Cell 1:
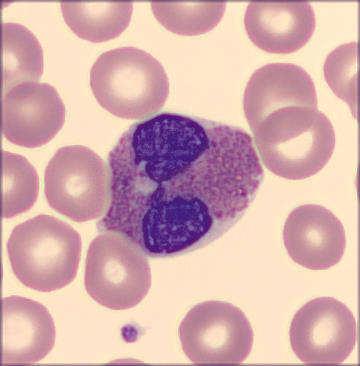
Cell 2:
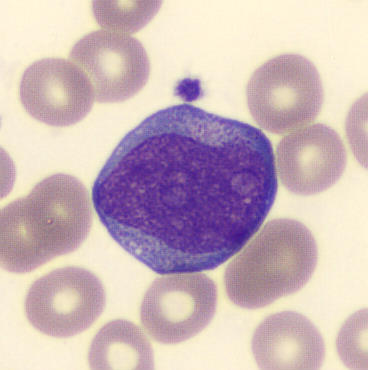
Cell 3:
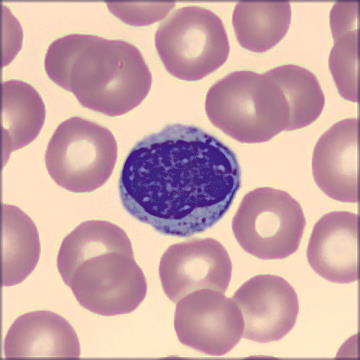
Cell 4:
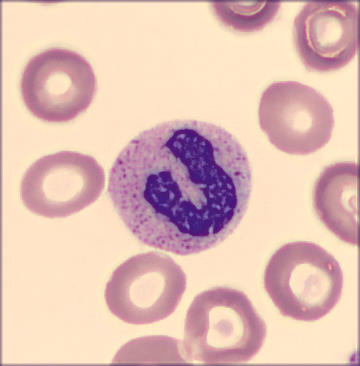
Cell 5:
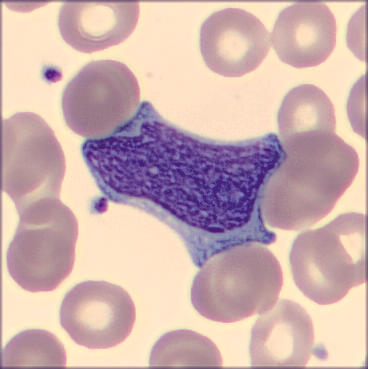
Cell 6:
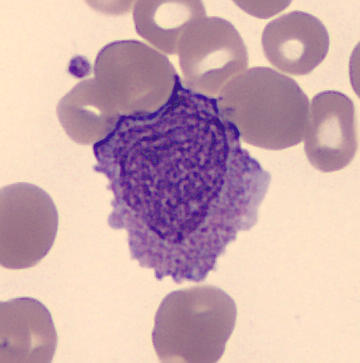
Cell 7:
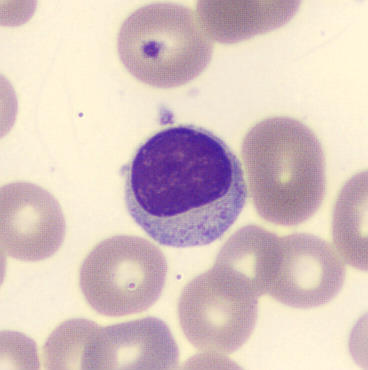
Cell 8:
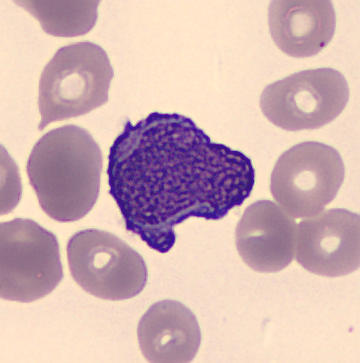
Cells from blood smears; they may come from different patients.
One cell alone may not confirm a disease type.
Cell 1: eosinophil
Cell 2: myeloblast
Cell 3: large granular lymphocyte
Cell 4: neutrophil
Cell 5: myeloblast
Cell 6: acute promyelocytic leukemia (AML-M3) cell
Cell 7: large granular lymphocyte
Cell 8: acute promyelocytic leukemia (AML-M3) cell